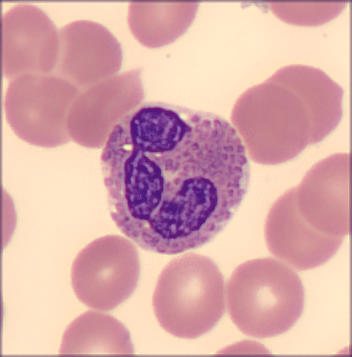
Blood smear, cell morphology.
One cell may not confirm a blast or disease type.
Eosinophil.